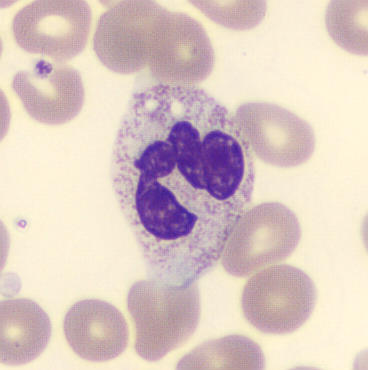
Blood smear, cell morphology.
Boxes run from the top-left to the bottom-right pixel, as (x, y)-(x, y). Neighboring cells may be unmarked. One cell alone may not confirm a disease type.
Neutrophil: (107, 78)-(254, 286)